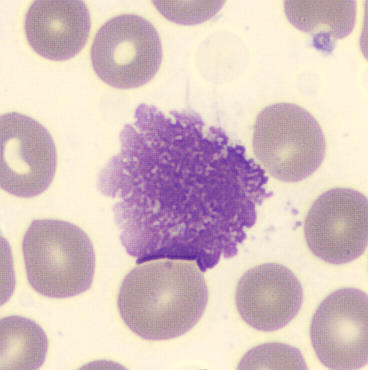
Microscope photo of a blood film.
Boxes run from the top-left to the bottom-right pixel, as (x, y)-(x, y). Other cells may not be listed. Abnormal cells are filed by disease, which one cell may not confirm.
(95, 101)-(271, 277): lysed cell